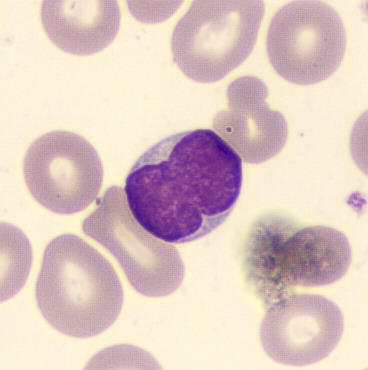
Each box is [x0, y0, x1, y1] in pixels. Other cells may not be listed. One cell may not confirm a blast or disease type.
Stained blood film.
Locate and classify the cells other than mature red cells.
Mantle cell lymphoma cell: [124, 125, 244, 245]